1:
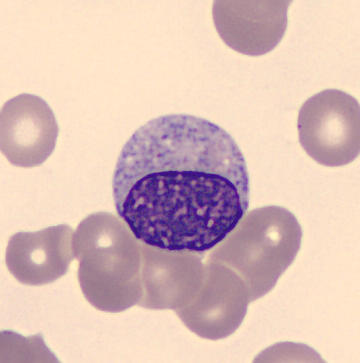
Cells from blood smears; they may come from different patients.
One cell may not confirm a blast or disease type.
Myelocyte.
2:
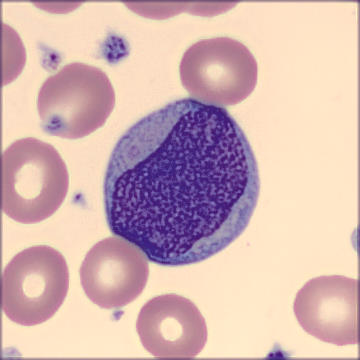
Myeloblast.